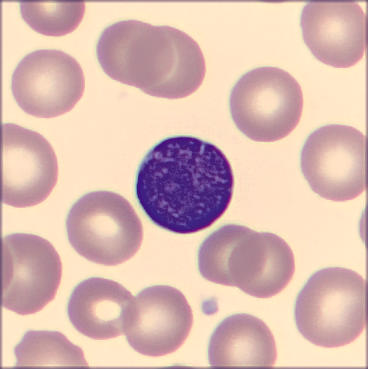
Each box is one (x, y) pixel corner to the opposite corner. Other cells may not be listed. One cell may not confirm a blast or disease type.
Blood smear, cell morphology.
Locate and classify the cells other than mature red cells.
Follicular lymphoma cell: (133, 133) to (233, 234)